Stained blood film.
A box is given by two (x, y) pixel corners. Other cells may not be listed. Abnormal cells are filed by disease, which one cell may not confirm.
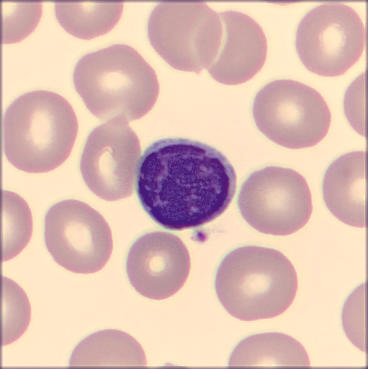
Chronic lymphocytic leukemia cell: (134, 135)-(235, 230)